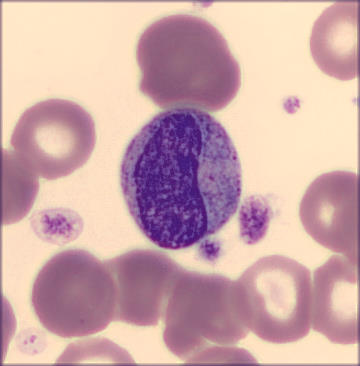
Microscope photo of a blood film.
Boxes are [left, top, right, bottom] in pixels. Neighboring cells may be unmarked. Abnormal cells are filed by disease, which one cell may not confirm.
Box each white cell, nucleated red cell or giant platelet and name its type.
Metamyelocyte: [118, 105, 242, 250]